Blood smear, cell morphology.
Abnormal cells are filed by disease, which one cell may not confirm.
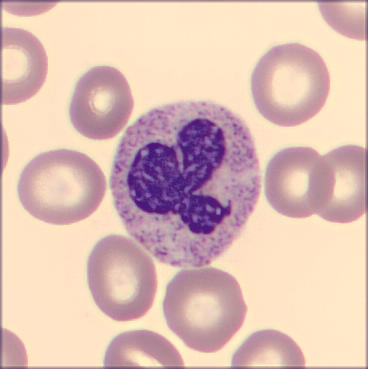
Neutrophil.